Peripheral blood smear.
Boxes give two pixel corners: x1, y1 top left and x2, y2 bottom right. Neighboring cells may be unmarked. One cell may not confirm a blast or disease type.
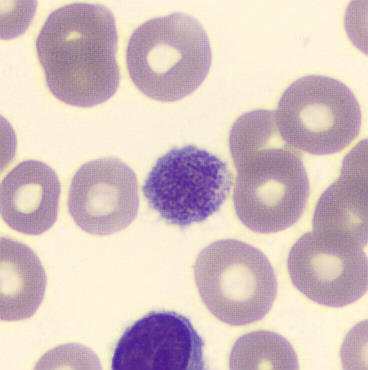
x1=142 y1=142 x2=232 y2=228: giant platelet